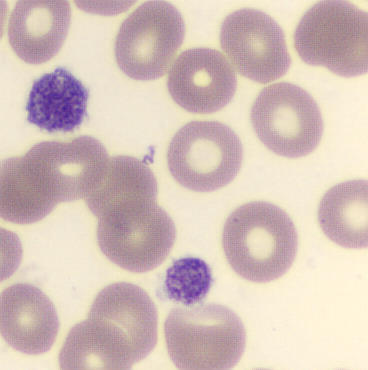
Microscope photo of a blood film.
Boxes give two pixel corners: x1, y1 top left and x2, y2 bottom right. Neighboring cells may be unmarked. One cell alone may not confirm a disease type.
Giant platelet: x1=22 y1=66 x2=89 y2=134